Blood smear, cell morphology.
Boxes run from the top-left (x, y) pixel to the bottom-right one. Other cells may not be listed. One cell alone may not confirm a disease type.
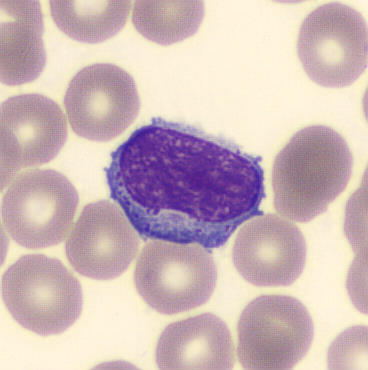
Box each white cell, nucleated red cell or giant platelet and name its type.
Hyperbasophilic/activated lymphocyte: (103, 113) to (265, 250)